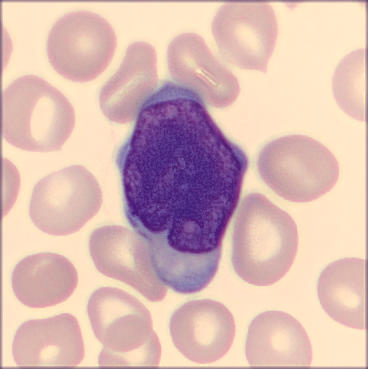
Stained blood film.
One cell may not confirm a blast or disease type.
The cell is a Sézary cell.